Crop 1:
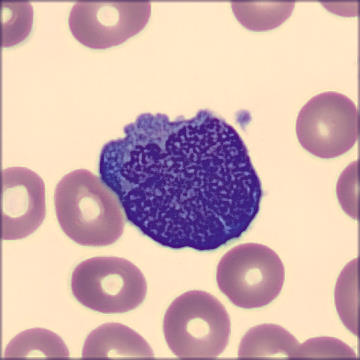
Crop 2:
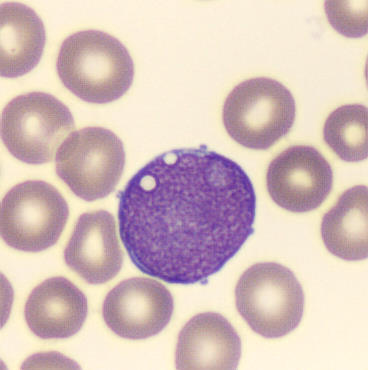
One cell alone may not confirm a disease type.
Stained blood films; one typed cell per picture, not always from one patient.
Crop 1: acute promyelocytic leukemia (AML-M3) cell
Crop 2: undifferentiated blast